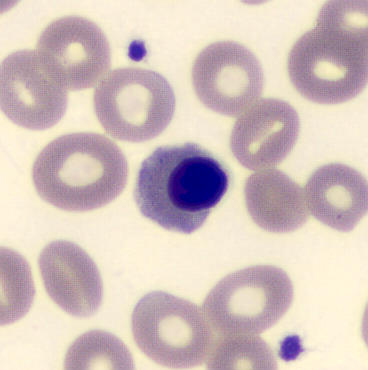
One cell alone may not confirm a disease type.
Stained blood film.
Classified as an erythroblast.